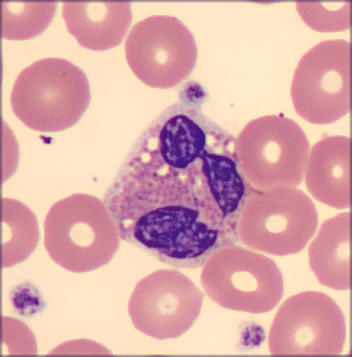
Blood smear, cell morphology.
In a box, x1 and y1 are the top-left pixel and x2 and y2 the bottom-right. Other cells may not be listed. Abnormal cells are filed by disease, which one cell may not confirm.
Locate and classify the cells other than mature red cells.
Eosinophil: x1=102 y1=95 x2=247 y2=270